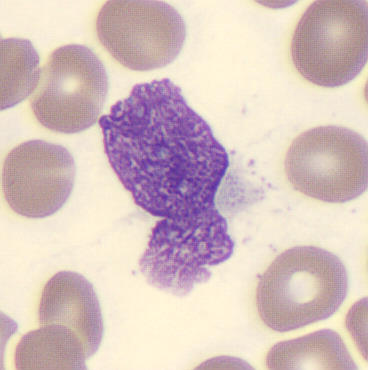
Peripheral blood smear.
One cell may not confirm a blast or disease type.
Classified as a lysed cell.